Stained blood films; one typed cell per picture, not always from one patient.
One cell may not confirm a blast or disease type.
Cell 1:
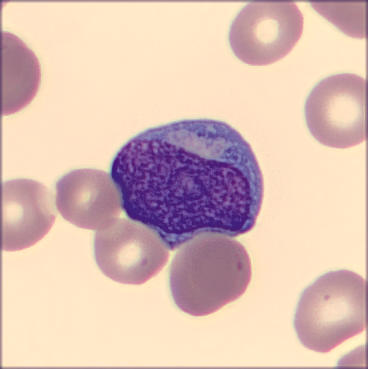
Myeloblast.
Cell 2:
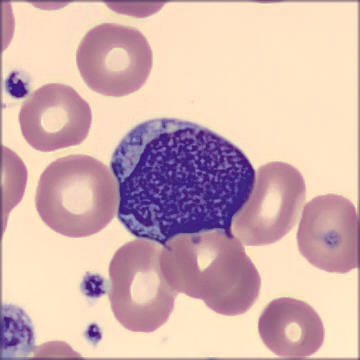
Myeloblast.
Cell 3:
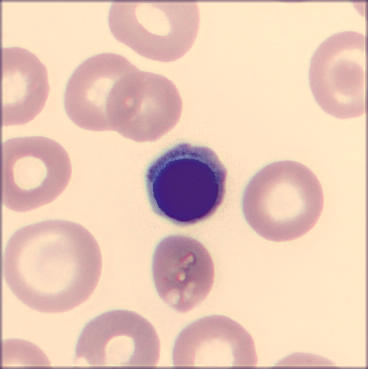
Erythroblast.